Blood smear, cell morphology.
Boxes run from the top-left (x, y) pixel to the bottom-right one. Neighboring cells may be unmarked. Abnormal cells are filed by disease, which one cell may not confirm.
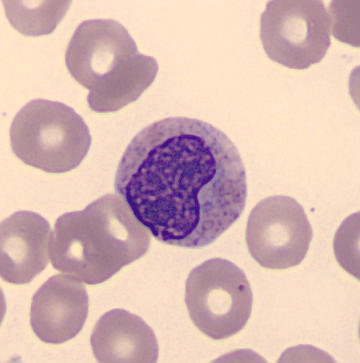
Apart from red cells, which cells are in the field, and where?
Metamyelocyte: (113, 114) to (250, 251)